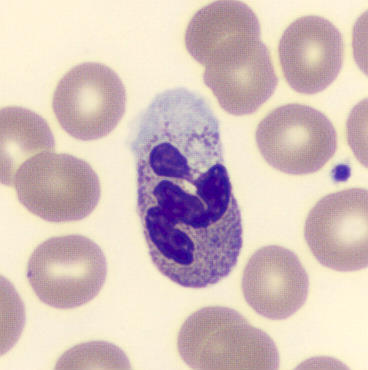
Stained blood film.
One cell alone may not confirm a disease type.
Neutrophil.